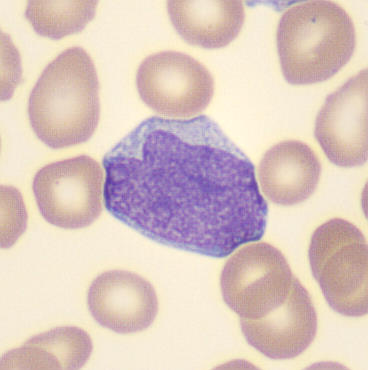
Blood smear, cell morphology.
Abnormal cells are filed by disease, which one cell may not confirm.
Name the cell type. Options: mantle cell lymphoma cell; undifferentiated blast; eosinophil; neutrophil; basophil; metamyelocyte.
The cell is an undifferentiated blast.